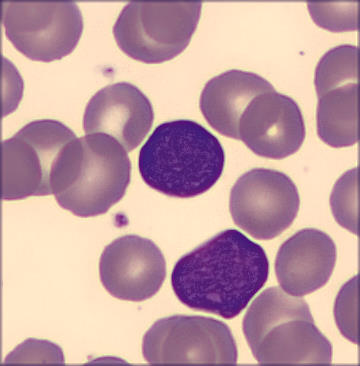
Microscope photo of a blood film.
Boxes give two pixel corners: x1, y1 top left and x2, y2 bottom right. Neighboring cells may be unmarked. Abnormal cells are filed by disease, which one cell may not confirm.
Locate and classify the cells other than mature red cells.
Follicular lymphoma cell: x1=138 y1=118 x2=224 y2=199
Follicular lymphoma cell: x1=170 y1=228 x2=269 y2=315